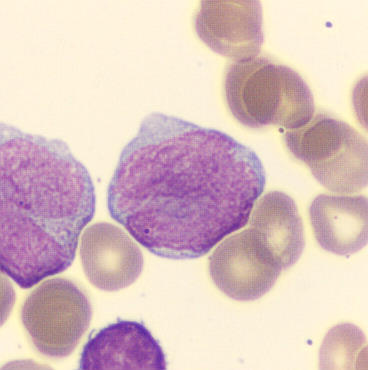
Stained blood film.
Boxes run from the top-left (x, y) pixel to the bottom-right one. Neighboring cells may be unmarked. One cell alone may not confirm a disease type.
Acute promyelocytic leukemia (AML-M3) cell: (104, 110) to (268, 262)